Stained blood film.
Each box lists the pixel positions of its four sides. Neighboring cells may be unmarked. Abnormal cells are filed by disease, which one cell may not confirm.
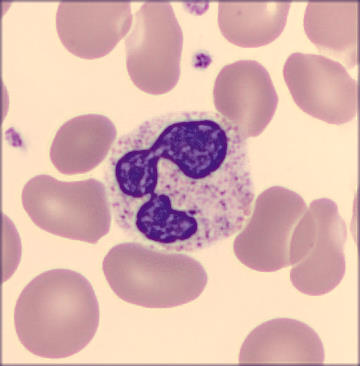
Neutrophil: left=107, top=105, right=252, bottom=254